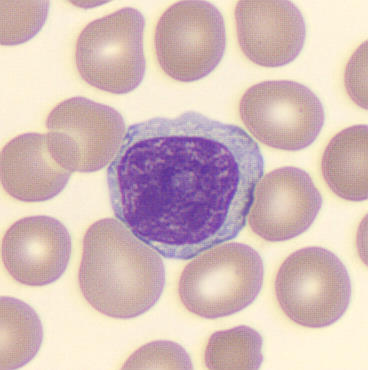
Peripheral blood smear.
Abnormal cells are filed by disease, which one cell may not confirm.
The cell is a mantle cell lymphoma cell.